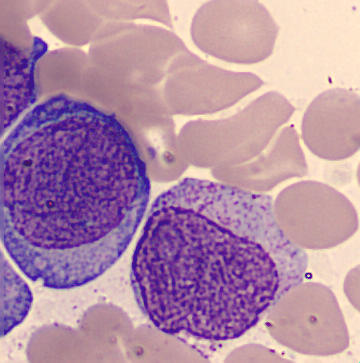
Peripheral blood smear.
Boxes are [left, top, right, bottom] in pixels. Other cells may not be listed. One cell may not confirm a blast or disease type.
Monoblast: [0, 90, 152, 291]